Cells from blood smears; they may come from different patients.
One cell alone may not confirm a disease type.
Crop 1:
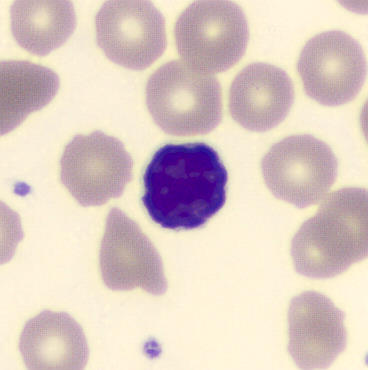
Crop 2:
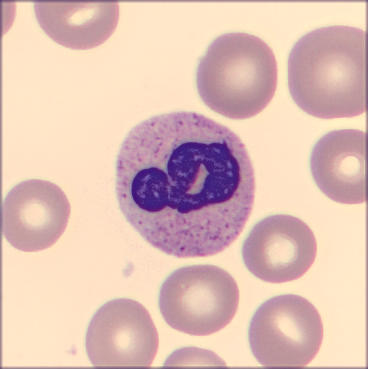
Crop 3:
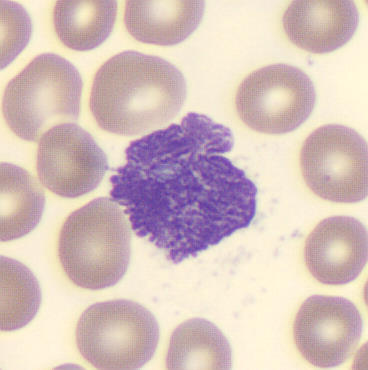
Crop 1: chronic lymphocytic leukemia cell
Crop 2: neutrophil
Crop 3: lysed cell